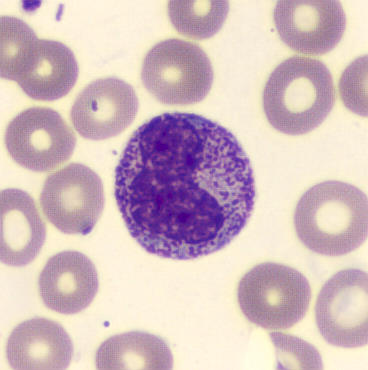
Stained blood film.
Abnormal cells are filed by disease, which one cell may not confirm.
Metamyelocyte.